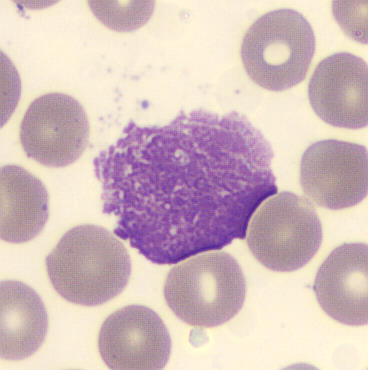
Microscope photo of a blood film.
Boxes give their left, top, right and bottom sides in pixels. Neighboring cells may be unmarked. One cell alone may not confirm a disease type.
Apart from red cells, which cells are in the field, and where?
Lysed cell: left=93, top=106, right=278, bottom=268